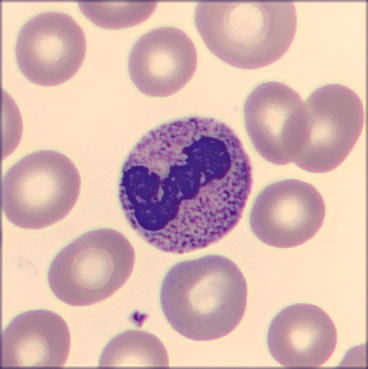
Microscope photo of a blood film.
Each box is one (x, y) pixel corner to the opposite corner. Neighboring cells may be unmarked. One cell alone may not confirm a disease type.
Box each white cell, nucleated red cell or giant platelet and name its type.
Neutrophil: (116, 115) to (254, 257)